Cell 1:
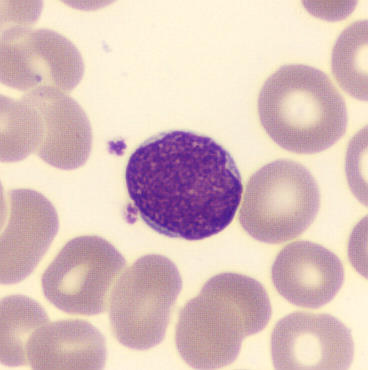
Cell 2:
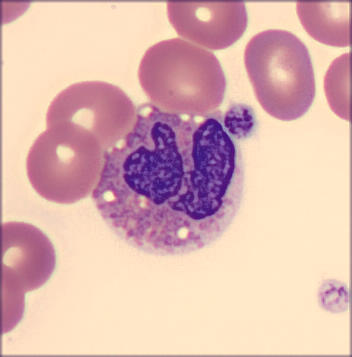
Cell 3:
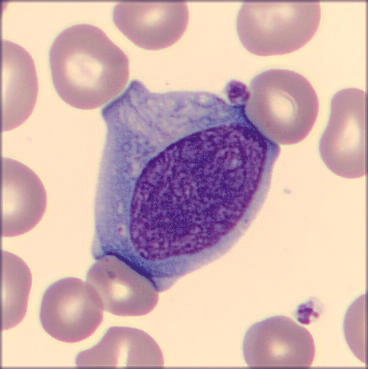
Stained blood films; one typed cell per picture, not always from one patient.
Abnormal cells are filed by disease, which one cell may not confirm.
Cell 1: undifferentiated blast
Cell 2: eosinophil
Cell 3: hyperbasophilic/activated lymphocyte